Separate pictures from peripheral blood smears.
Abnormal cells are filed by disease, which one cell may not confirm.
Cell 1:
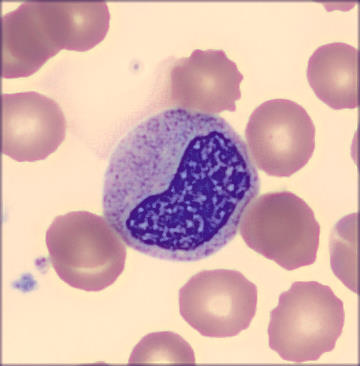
Metamyelocyte.
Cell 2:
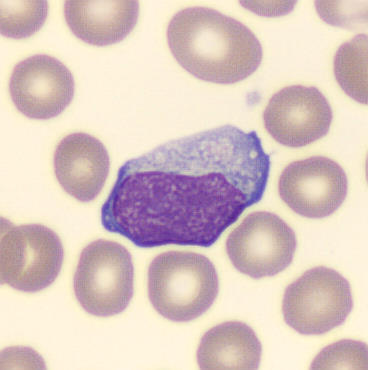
Hyperbasophilic/activated lymphocyte.
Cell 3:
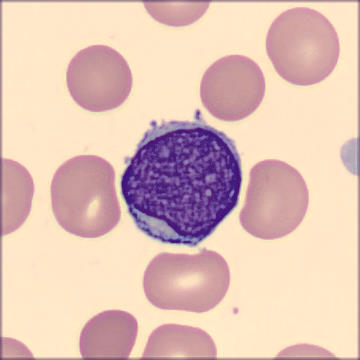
Undifferentiated blast.
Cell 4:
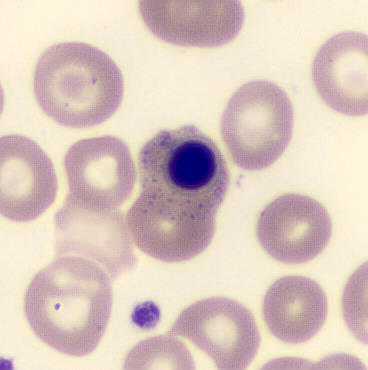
Erythroblast.